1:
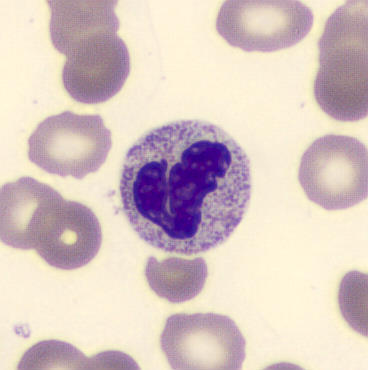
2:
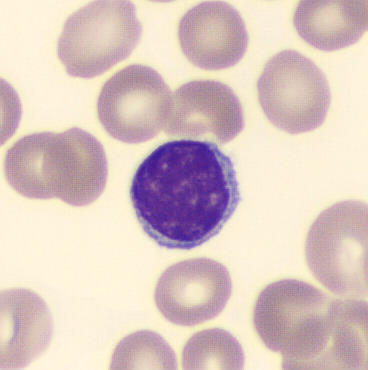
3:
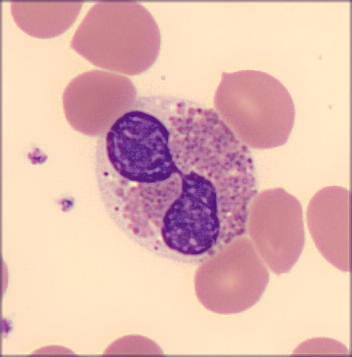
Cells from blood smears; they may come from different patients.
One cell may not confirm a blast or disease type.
1: neutrophil
2: marginal zone lymphoma cell
3: eosinophil